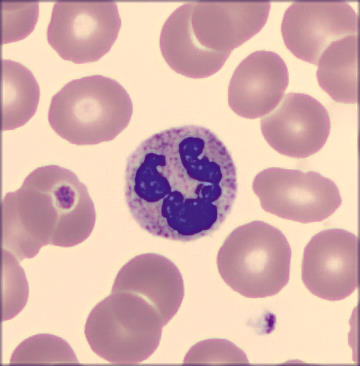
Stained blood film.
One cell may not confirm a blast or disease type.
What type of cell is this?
This is a neutrophil.